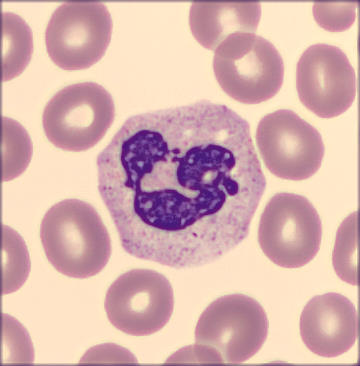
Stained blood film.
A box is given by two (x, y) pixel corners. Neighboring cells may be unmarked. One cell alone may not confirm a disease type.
Neutrophil: (94, 99)-(267, 270)